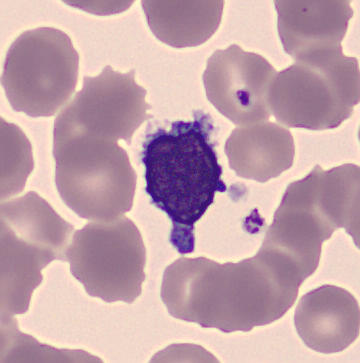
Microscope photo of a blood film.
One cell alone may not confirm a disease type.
The cell is a lymphocyte.